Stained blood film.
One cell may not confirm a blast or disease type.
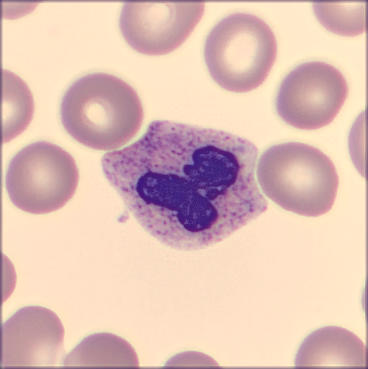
Cell type: neutrophil.